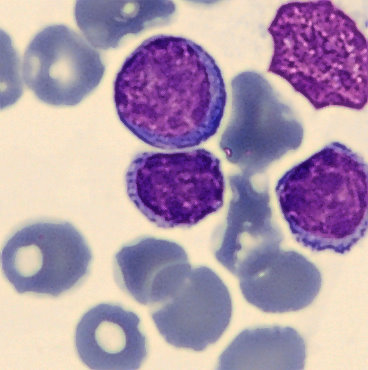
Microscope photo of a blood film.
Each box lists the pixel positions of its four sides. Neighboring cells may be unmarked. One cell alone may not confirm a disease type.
4 cells are marked: chronic lymphocytic leukemia cell (4).
left=110, top=31, right=228, bottom=150: chronic lymphocytic leukemia cell
left=123, top=148, right=226, bottom=230: chronic lymphocytic leukemia cell
left=265, top=0, right=367, bottom=112: chronic lymphocytic leukemia cell
left=273, top=139, right=368, bottom=255: chronic lymphocytic leukemia cell